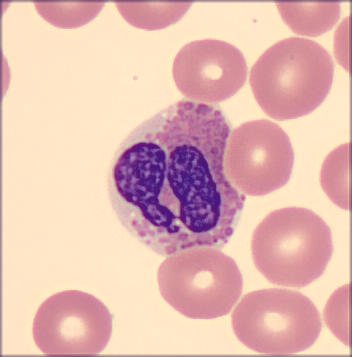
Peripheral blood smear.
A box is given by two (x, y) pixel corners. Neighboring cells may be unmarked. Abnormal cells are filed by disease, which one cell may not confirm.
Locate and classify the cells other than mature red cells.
Eosinophil: (108, 96)-(244, 258)